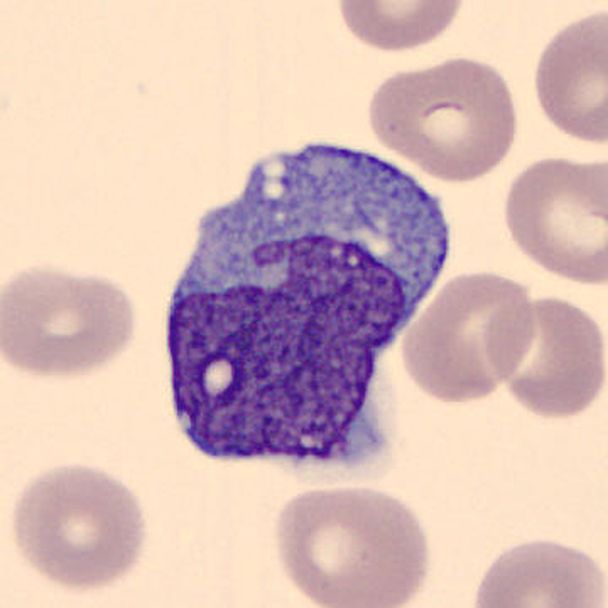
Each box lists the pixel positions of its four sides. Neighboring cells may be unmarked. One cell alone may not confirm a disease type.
Peripheral blood smear.
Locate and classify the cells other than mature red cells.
Monocyte: left=163, top=139, right=449, bottom=481